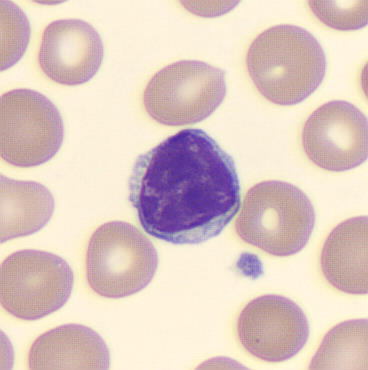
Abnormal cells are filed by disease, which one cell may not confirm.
Microscope photo of a blood film.
Chronic lymphocytic leukemia cell.